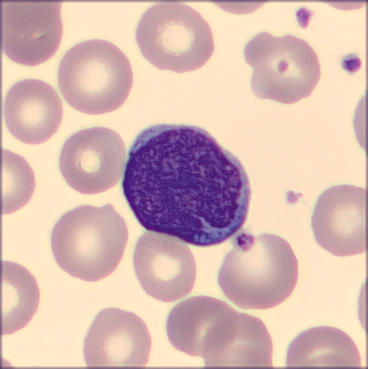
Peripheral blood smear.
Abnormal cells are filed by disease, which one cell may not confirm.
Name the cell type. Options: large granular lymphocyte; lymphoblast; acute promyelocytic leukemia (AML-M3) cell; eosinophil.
The cell is a lymphoblast.